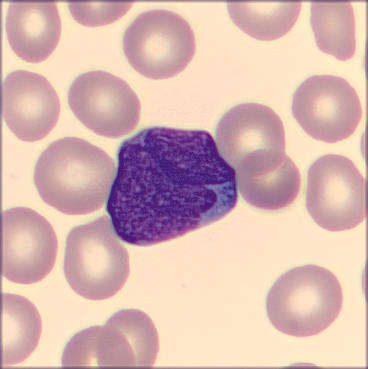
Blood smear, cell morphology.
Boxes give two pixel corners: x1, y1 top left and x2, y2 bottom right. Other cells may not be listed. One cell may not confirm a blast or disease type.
x1=104 y1=122 x2=239 y2=248: lymphoblast